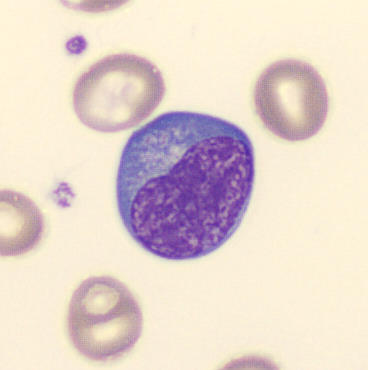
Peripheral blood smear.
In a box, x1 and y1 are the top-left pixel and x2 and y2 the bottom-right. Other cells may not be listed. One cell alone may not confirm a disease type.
Hyperbasophilic/activated lymphocyte: x1=113 y1=108 x2=259 y2=263